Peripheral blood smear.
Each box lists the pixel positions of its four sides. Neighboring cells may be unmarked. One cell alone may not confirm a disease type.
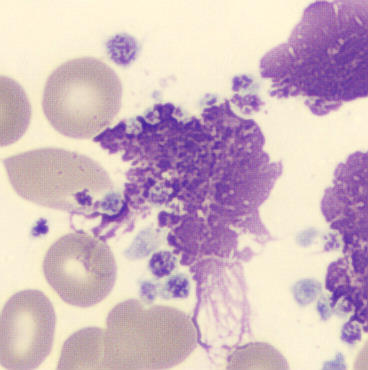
Lysed cell: left=99, top=96, right=281, bottom=239